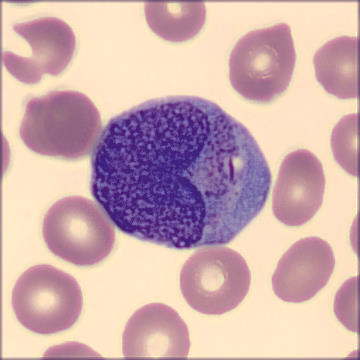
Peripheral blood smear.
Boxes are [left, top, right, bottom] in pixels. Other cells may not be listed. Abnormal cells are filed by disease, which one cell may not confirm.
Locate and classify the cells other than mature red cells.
Acute promyelocytic leukemia (AML-M3) cell: [89, 93, 271, 252]